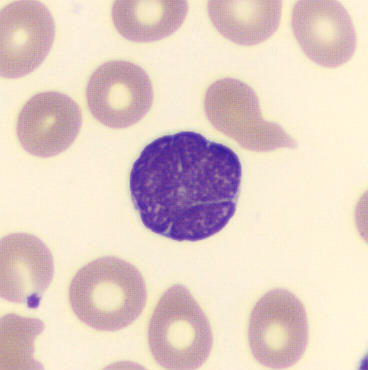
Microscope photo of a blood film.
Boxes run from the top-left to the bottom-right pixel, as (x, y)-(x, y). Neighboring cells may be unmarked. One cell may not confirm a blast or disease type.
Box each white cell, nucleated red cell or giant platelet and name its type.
Mantle cell lymphoma cell: (127, 127)-(244, 243)
Mantle cell lymphoma cell: (349, 343)-(367, 369)